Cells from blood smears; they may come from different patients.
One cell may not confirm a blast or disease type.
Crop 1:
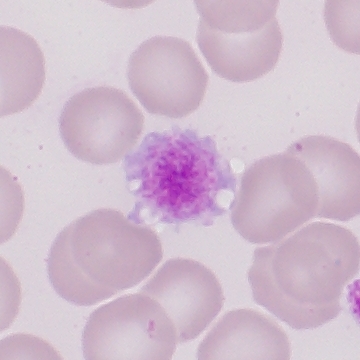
Giant platelet.
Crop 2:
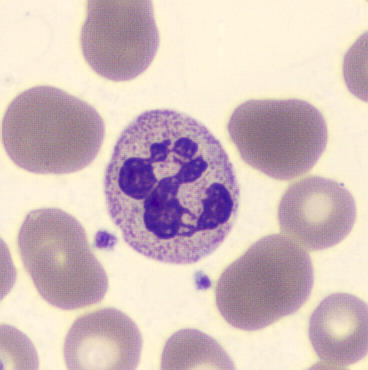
Neutrophil.
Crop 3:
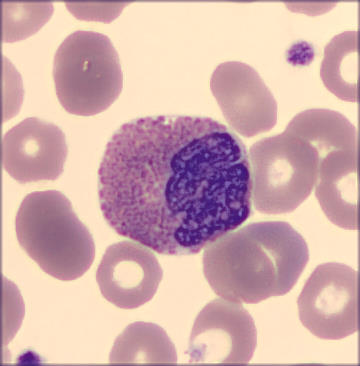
Eosinophil.